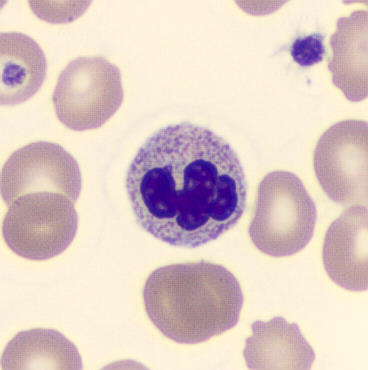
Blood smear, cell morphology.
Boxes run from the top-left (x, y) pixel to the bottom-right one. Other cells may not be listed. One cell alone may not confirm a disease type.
(124, 120) to (250, 251): neutrophil